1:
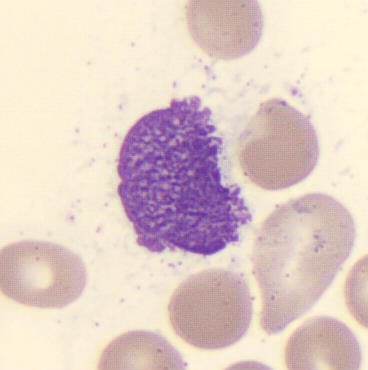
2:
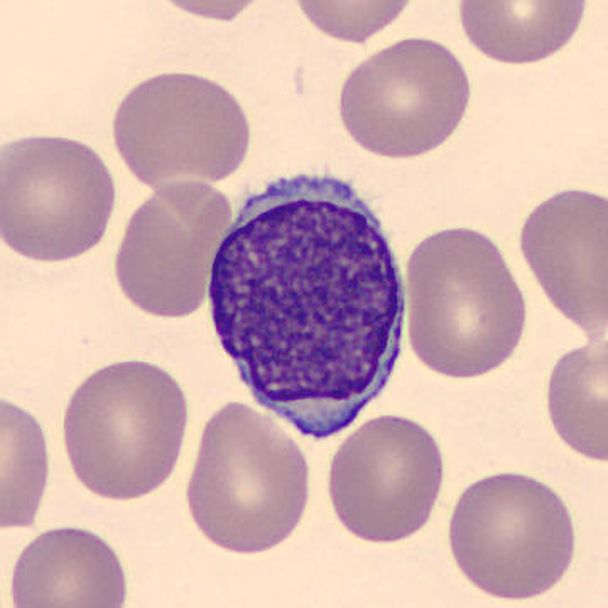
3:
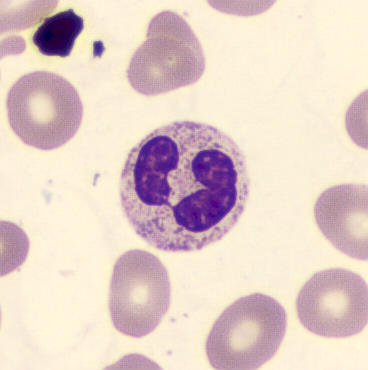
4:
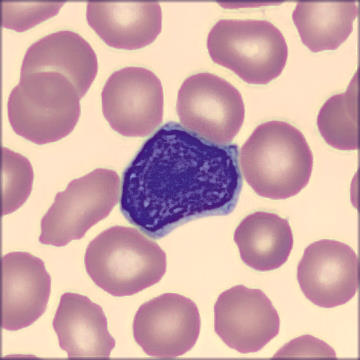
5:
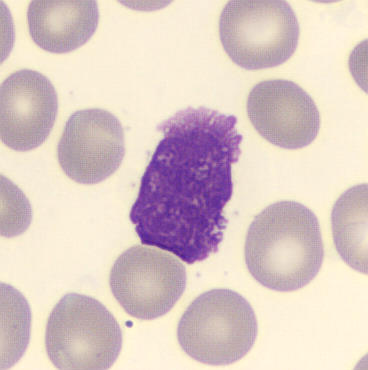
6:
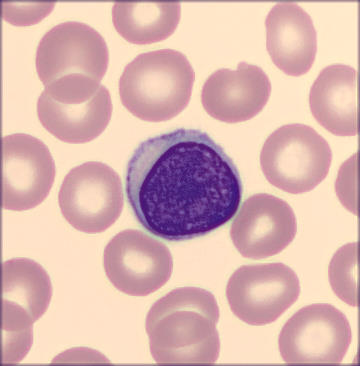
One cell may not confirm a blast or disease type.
Separate pictures from peripheral blood smears.
1: lysed cell
2: marginal zone lymphoma cell
3: neutrophil
4: chronic lymphocytic leukemia cell
5: lysed cell
6: lymphocyte